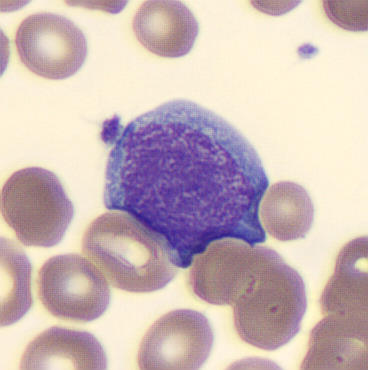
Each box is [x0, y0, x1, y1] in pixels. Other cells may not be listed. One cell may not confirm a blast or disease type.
Microscope photo of a blood film.
Undifferentiated blast: [102, 98, 271, 267]